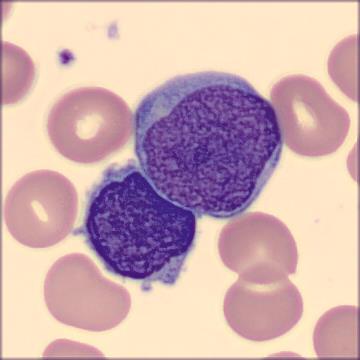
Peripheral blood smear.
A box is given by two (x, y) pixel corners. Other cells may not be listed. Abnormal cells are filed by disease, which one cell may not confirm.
Undifferentiated blast: (83, 159)-(199, 288)
Undifferentiated blast: (132, 68)-(284, 220)